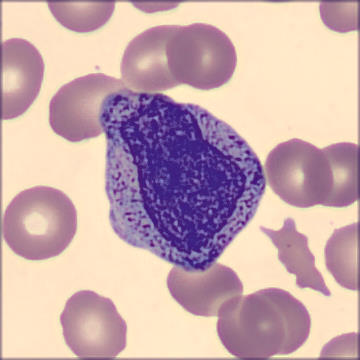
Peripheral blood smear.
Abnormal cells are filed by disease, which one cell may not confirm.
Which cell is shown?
The cell is an acute promyelocytic leukemia (AML-M3) cell.